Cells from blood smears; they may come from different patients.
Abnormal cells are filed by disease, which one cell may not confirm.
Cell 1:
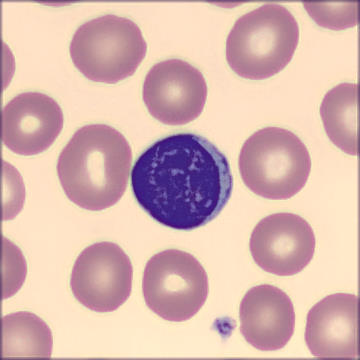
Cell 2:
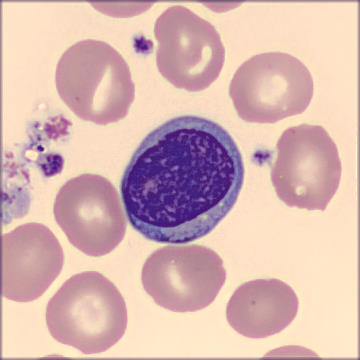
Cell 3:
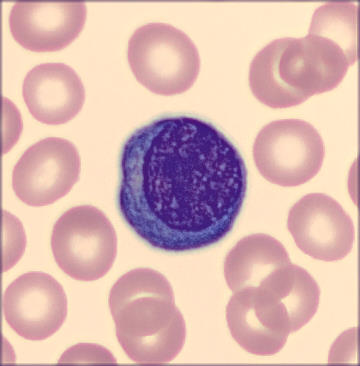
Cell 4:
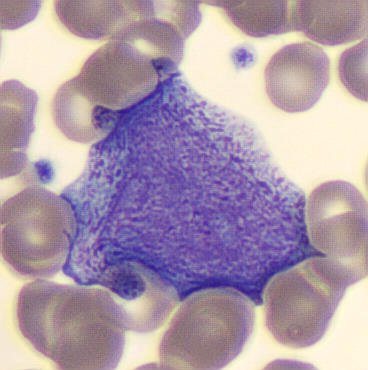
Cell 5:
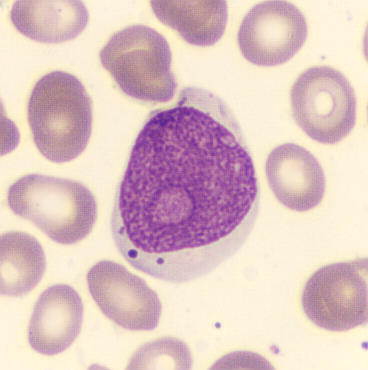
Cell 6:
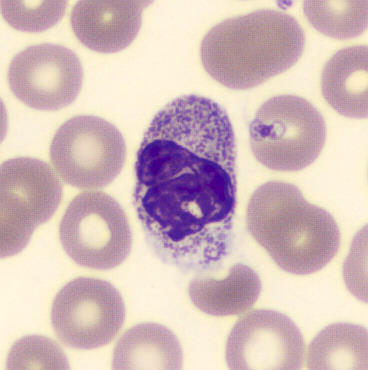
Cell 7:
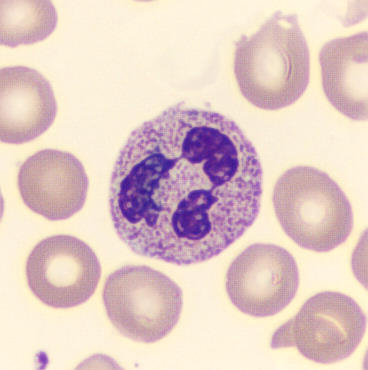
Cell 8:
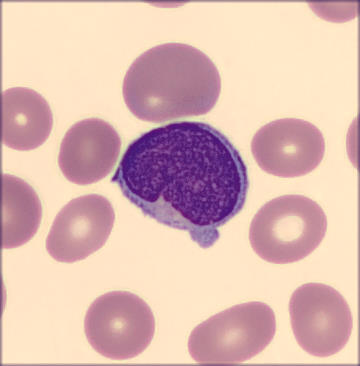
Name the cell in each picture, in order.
Cell 1: chronic lymphocytic leukemia cell
Cell 2: large granular lymphocyte
Cell 3: hyperbasophilic/activated lymphocyte
Cell 4: promyelocyte
Cell 5: lymphoblast
Cell 6: neutrophil
Cell 7: neutrophil
Cell 8: follicular lymphoma cell